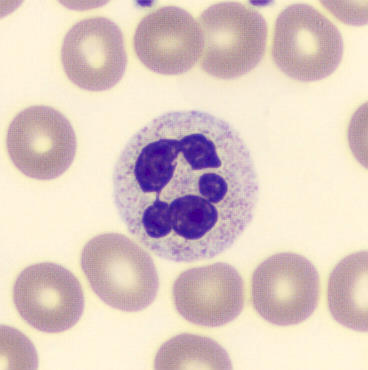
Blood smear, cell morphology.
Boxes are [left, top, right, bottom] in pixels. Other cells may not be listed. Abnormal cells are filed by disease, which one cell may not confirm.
Neutrophil: [111, 108, 260, 265]